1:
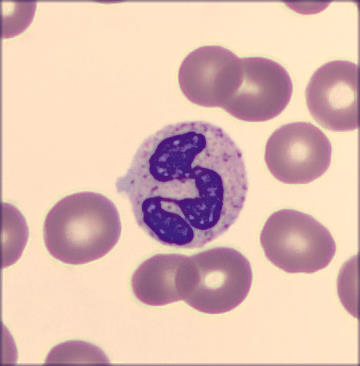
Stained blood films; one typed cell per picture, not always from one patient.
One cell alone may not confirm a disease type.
Neutrophil.
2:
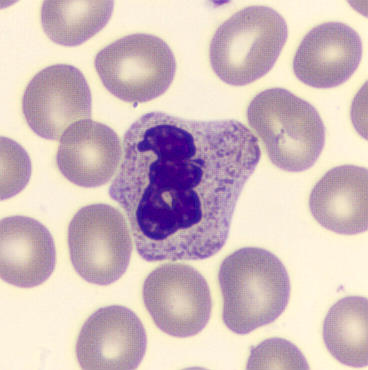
Neutrophil.
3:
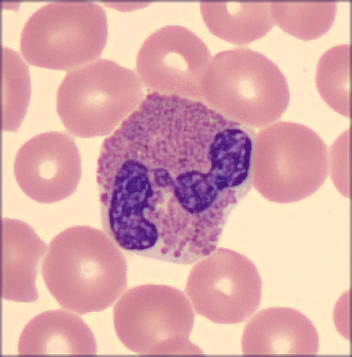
Eosinophil.